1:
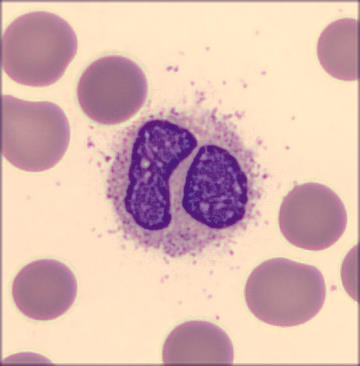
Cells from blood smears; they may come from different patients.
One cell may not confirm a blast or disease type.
Lysed cell.
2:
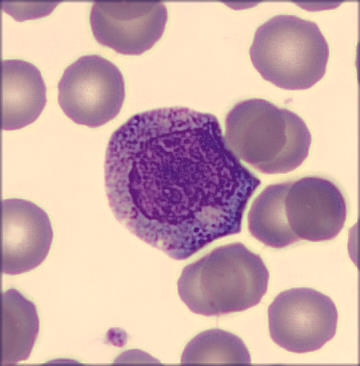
Promyelocyte.